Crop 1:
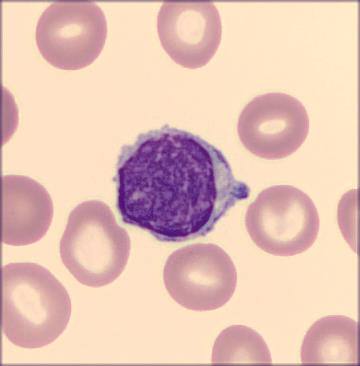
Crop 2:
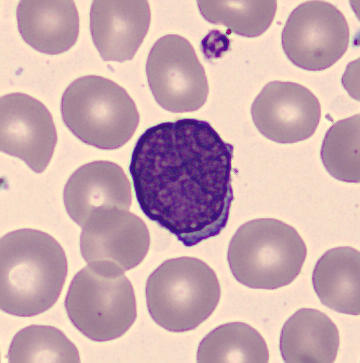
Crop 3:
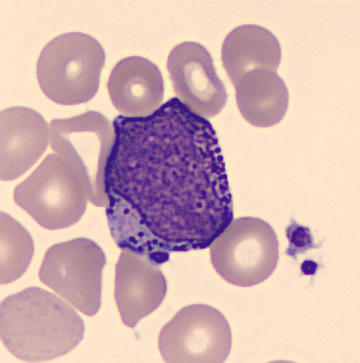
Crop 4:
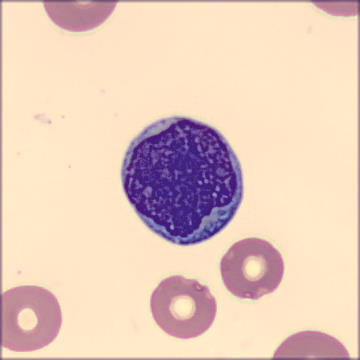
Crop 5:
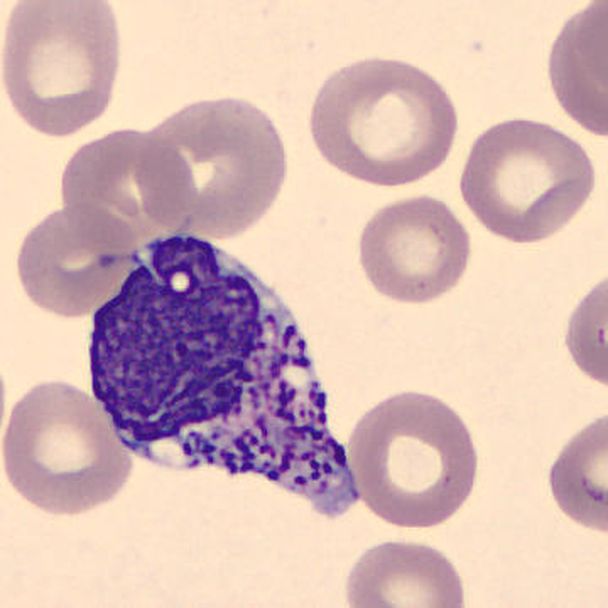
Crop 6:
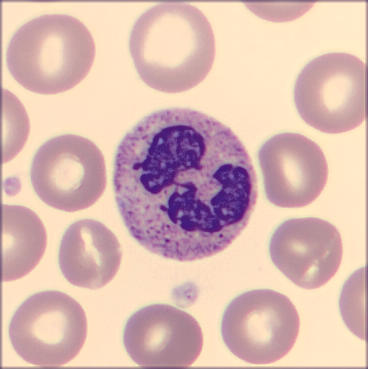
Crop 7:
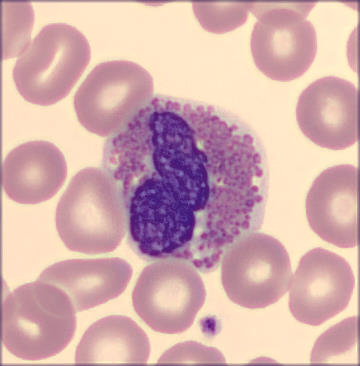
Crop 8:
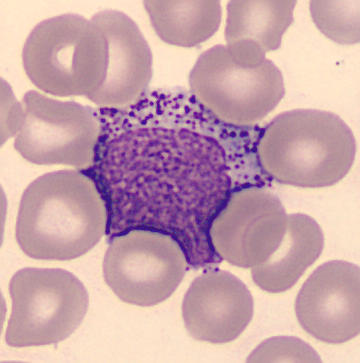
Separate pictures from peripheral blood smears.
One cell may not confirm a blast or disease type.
Crop 1: chronic lymphocytic leukemia cell
Crop 2: Sézary cell
Crop 3: large granular lymphocyte
Crop 4: lymphoblast
Crop 5: large granular lymphocyte
Crop 6: neutrophil
Crop 7: eosinophil
Crop 8: promyelocyte